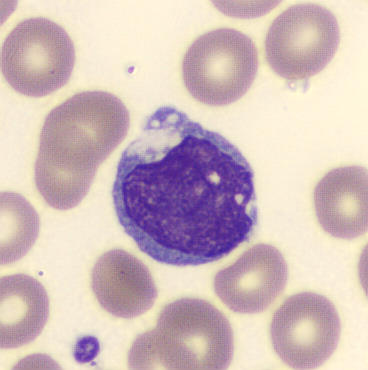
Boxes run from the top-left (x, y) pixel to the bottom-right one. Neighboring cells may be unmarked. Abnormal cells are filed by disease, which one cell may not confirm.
Microscope photo of a blood film.
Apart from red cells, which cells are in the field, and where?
Monocyte: (109, 107) to (261, 269)